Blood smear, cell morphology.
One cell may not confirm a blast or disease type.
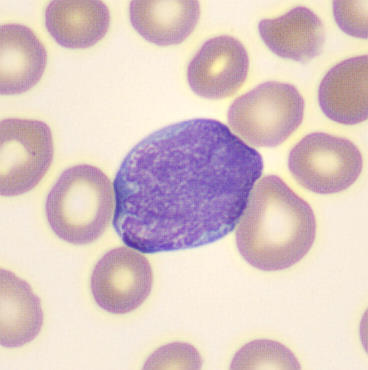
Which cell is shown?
This is an undifferentiated blast.